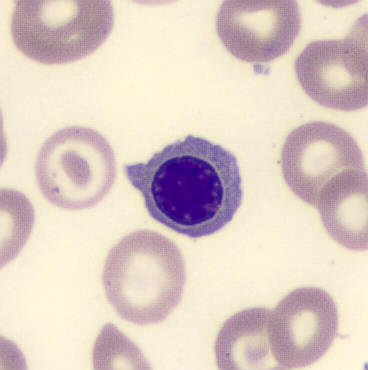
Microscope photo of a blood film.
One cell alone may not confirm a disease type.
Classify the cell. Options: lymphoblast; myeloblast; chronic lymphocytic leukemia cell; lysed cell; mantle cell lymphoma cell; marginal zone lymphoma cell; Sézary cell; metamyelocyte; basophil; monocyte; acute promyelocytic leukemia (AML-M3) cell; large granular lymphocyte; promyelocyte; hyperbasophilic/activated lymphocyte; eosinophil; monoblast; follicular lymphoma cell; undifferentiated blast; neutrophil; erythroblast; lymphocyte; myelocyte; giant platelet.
Erythroblast.